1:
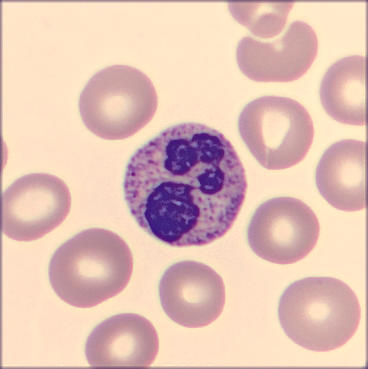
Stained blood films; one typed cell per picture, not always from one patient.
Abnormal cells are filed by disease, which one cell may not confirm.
Neutrophil.
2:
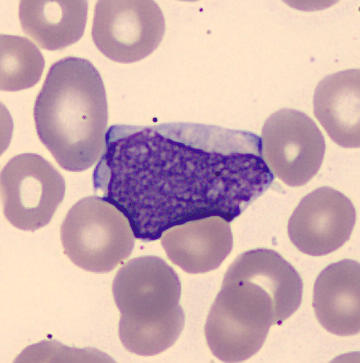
Myeloblast.
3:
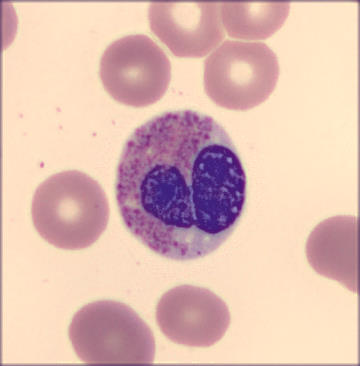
Eosinophil.
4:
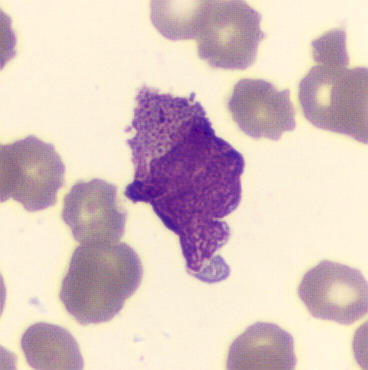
Acute promyelocytic leukemia (AML-M3) cell.
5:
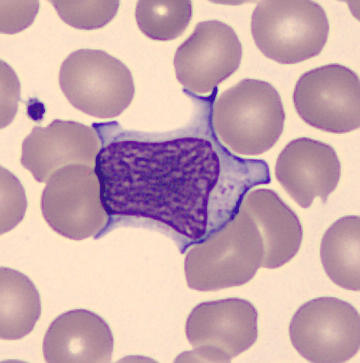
Large granular lymphocyte.
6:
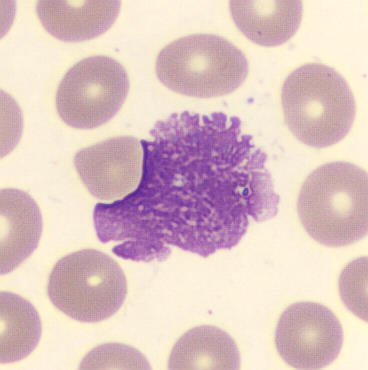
Lysed cell.